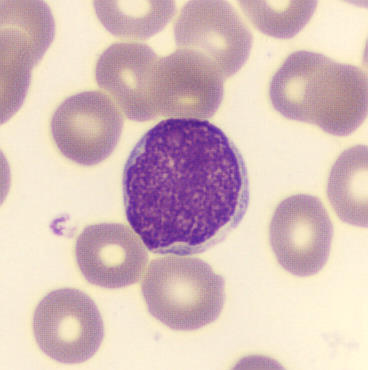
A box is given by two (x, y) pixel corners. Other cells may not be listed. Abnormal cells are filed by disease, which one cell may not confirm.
Blood smear, cell morphology.
Undifferentiated blast: (120, 117)-(253, 257)